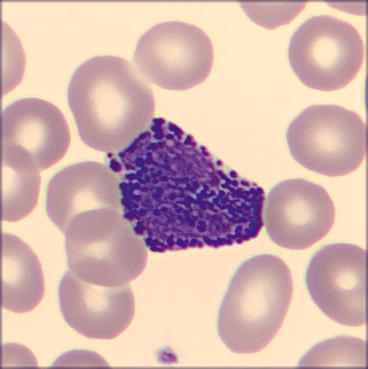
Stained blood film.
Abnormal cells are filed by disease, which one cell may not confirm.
This is a basophil.